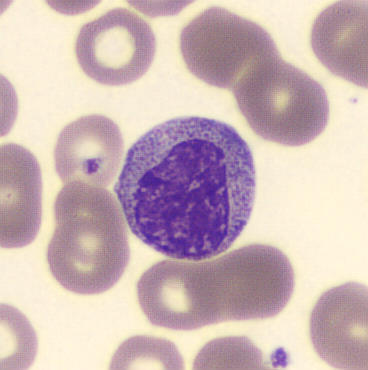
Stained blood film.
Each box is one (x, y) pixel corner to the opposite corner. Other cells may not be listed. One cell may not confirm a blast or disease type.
Myelocyte: (114, 115) to (260, 262)